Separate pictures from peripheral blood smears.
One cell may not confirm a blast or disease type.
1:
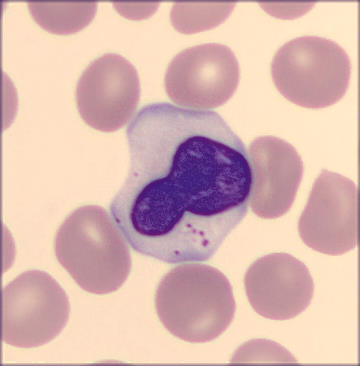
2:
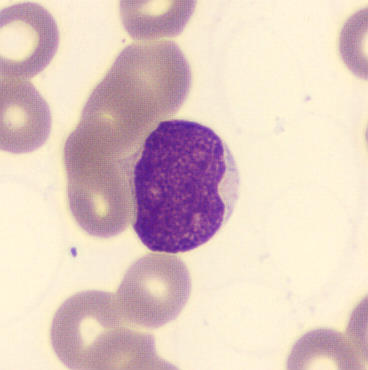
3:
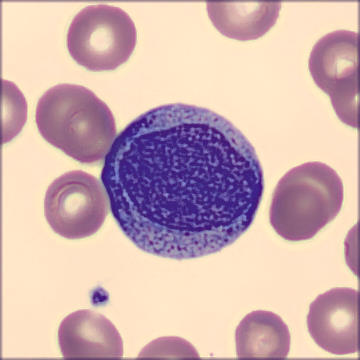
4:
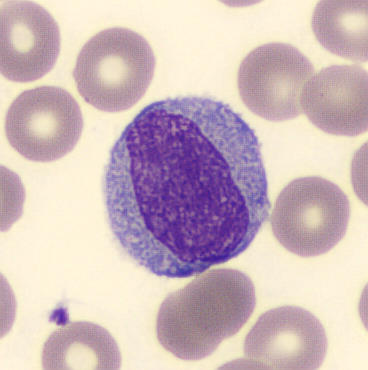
1: large granular lymphocyte
2: myeloblast
3: acute promyelocytic leukemia (AML-M3) cell
4: hyperbasophilic/activated lymphocyte